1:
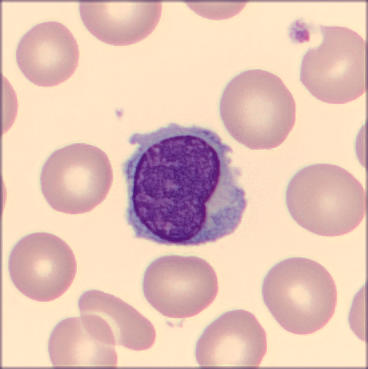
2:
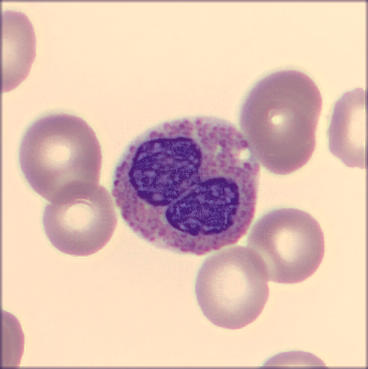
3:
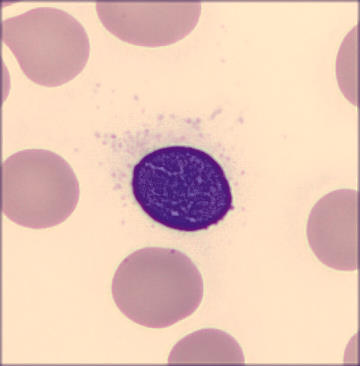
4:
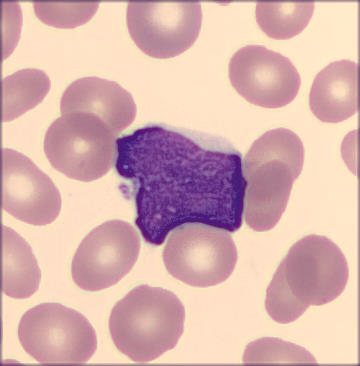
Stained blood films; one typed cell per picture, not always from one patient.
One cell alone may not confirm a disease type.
1: lymphocyte
2: eosinophil
3: lysed cell
4: lymphoblast